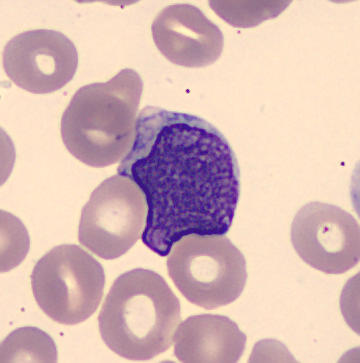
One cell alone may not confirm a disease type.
Peripheral blood smear.
Cell type: undifferentiated blast.